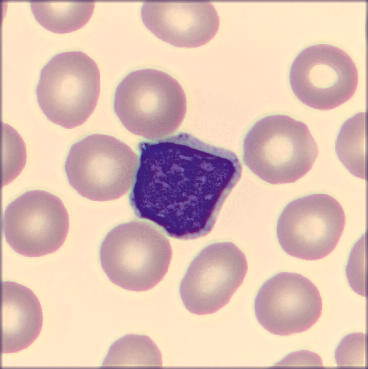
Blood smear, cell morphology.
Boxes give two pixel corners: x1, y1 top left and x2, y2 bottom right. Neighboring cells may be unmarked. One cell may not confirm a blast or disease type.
x1=128 y1=131 x2=241 y2=239: chronic lymphocytic leukemia cell